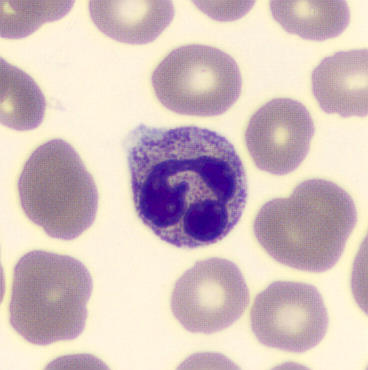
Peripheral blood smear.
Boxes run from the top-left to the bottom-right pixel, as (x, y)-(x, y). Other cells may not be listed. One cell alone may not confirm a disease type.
Neutrophil: (124, 121)-(251, 251)